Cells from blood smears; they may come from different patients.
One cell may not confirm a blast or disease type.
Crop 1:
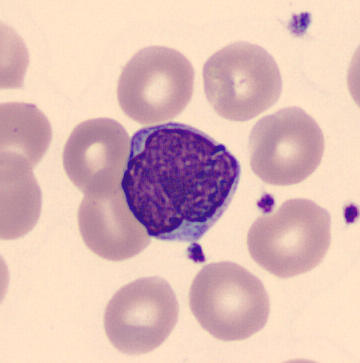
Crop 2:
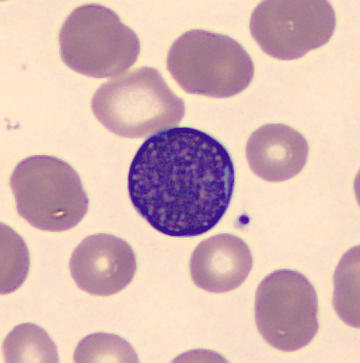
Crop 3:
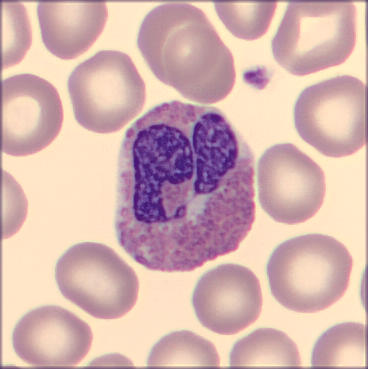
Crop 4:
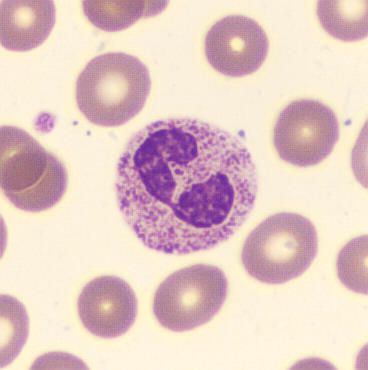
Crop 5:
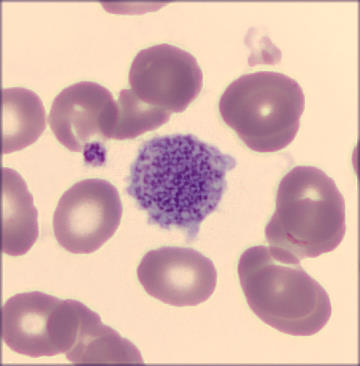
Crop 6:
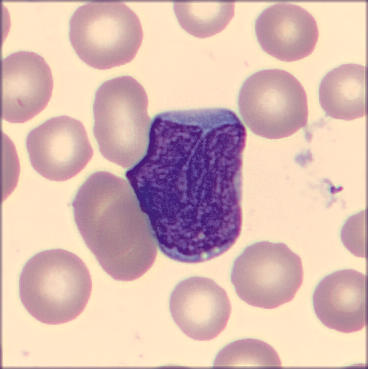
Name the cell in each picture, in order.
Crop 1: chronic lymphocytic leukemia cell
Crop 2: lymphoblast
Crop 3: eosinophil
Crop 4: neutrophil
Crop 5: giant platelet
Crop 6: lymphoblast